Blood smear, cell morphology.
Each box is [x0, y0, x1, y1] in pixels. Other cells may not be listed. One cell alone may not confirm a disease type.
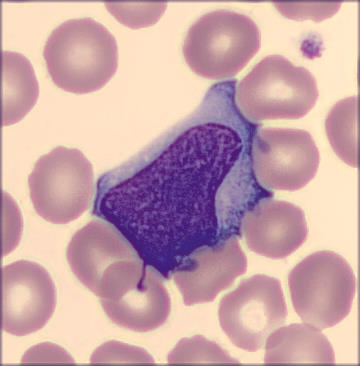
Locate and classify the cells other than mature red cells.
Hyperbasophilic/activated lymphocyte: [92, 87, 261, 291]